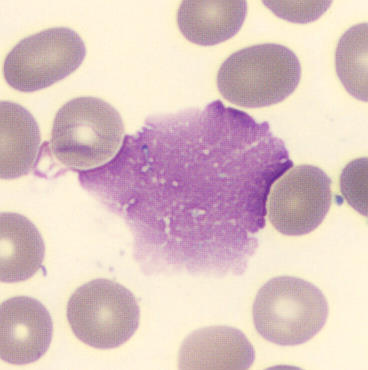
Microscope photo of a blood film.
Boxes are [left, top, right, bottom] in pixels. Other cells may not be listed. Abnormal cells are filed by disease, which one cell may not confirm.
Lysed cell: [77, 99, 295, 280]